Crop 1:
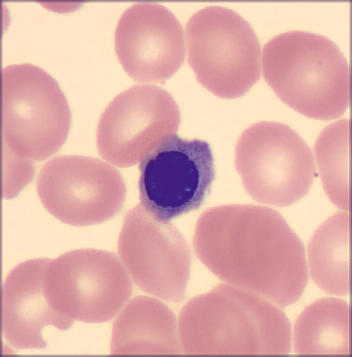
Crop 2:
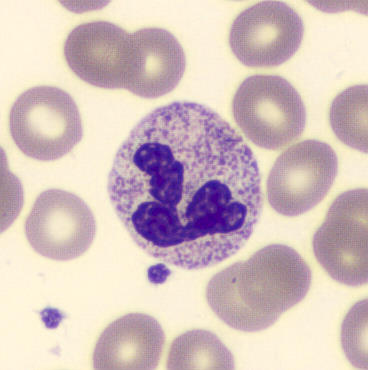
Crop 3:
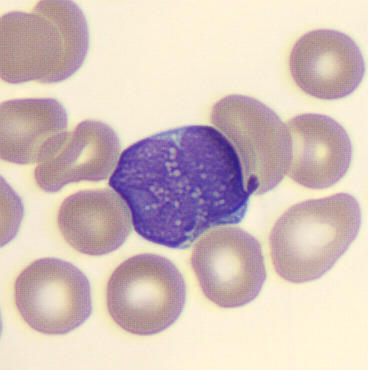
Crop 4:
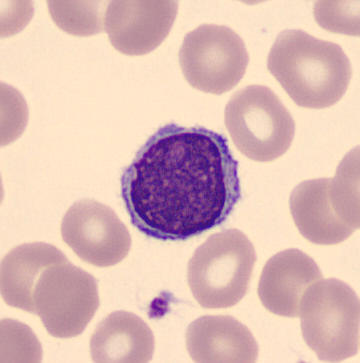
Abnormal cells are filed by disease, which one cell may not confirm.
Cells from blood smears; they may come from different patients.
Crop 1: erythroblast
Crop 2: neutrophil
Crop 3: myeloblast
Crop 4: marginal zone lymphoma cell